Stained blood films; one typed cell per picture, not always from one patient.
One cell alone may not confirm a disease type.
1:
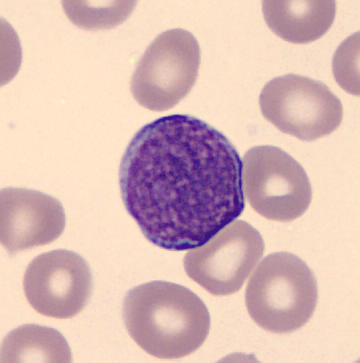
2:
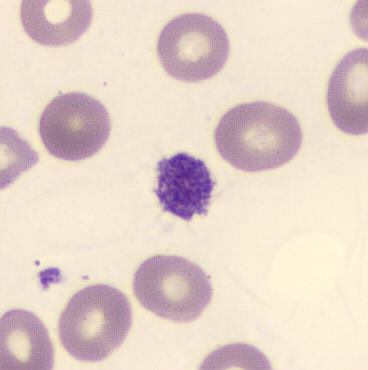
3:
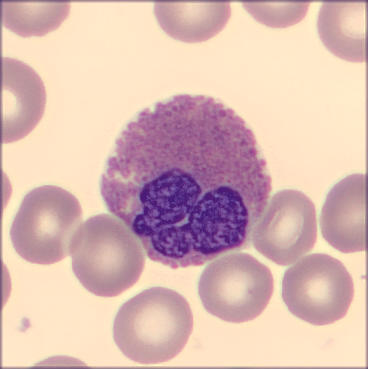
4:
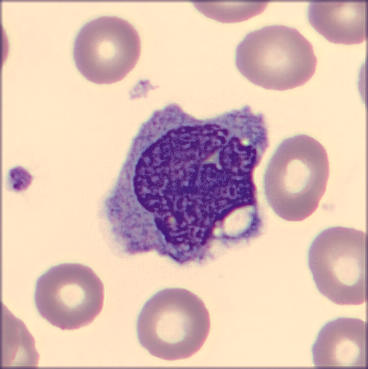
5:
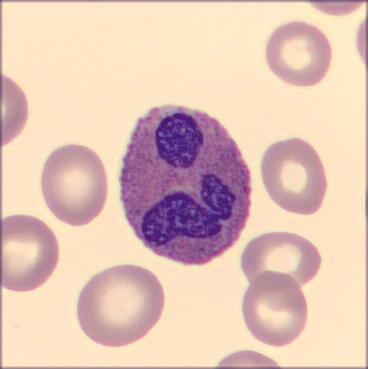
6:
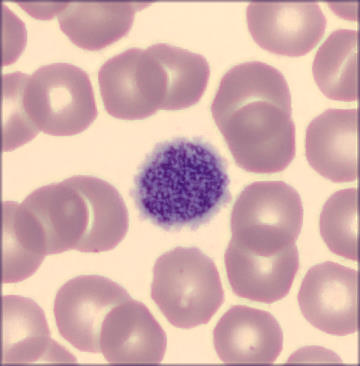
1: lymphoblast
2: giant platelet
3: eosinophil
4: monocyte
5: eosinophil
6: giant platelet